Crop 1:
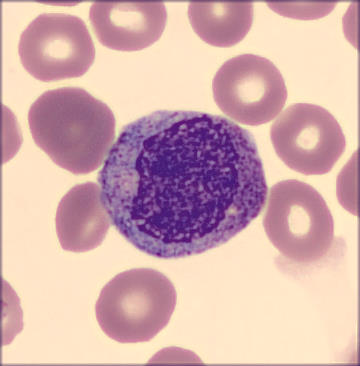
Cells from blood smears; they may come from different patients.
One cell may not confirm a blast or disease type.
Myelocyte.
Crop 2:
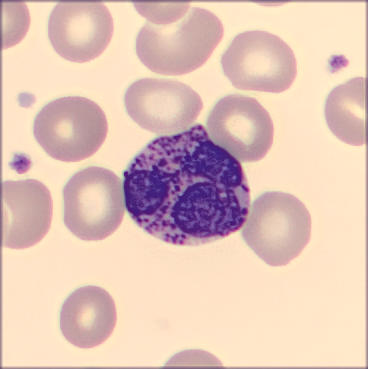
Basophil.
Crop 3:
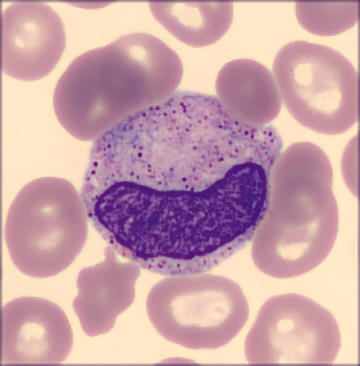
Metamyelocyte.
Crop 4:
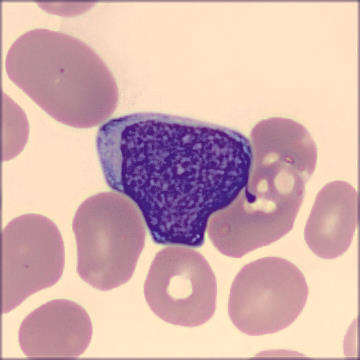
Undifferentiated blast.